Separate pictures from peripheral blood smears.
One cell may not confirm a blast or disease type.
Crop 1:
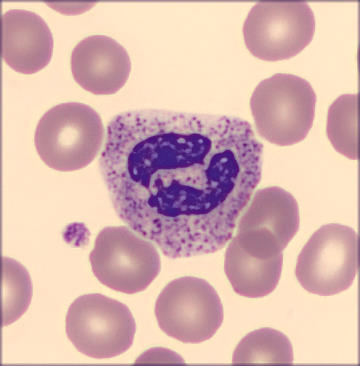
Neutrophil.
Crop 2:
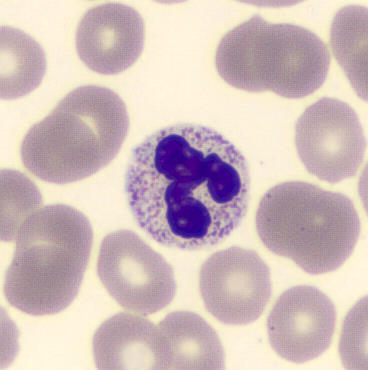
Neutrophil.
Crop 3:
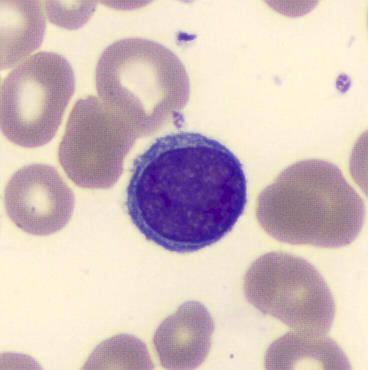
Lymphocyte.
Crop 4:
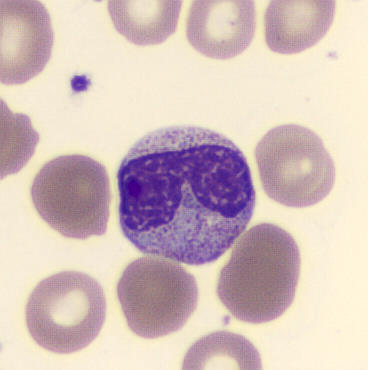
Metamyelocyte.
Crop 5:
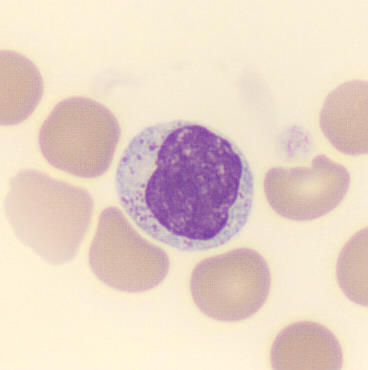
Large granular lymphocyte.
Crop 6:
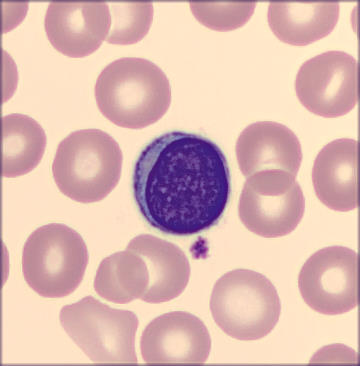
Lymphocyte.